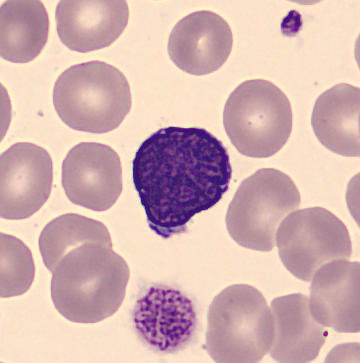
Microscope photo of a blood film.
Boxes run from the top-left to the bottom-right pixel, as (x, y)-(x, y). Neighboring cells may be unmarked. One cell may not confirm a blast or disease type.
Sézary cell: (130, 123)-(231, 237)